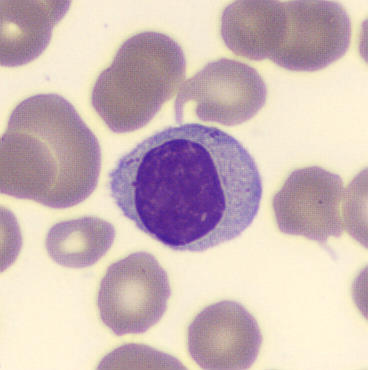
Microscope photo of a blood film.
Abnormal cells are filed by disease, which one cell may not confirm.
This is a hyperbasophilic/activated lymphocyte.